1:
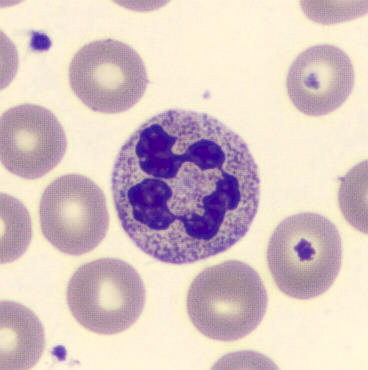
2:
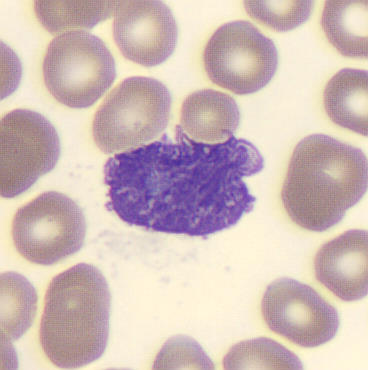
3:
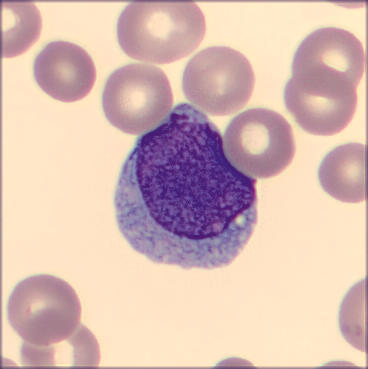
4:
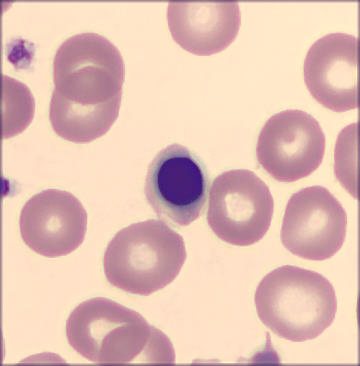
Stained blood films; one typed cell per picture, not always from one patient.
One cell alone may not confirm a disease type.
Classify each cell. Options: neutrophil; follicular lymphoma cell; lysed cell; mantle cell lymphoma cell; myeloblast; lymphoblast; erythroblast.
1: neutrophil
2: lysed cell
3: myeloblast
4: erythroblast